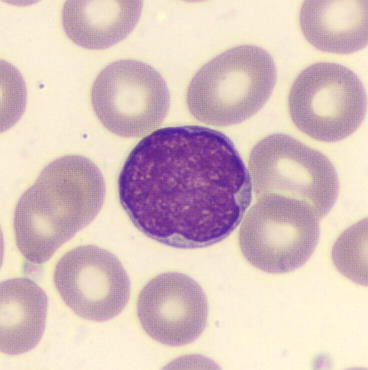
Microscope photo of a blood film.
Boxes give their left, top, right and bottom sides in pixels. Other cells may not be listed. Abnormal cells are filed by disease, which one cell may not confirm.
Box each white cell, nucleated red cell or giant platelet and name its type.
Mantle cell lymphoma cell: left=114, top=123, right=253, bottom=252